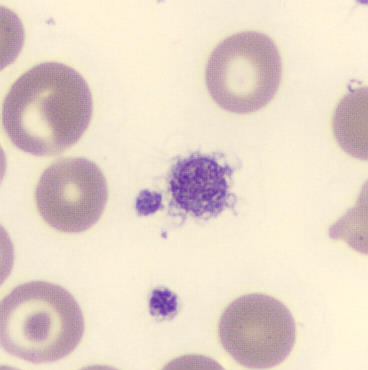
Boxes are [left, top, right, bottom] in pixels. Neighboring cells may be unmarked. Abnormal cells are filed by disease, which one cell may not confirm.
Blood smear, cell morphology.
Giant platelet: [165, 149, 238, 223]